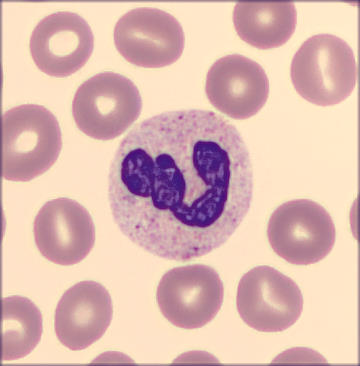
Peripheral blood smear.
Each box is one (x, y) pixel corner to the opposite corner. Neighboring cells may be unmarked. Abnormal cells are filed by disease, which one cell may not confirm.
Neutrophil: (106, 107) to (254, 262)